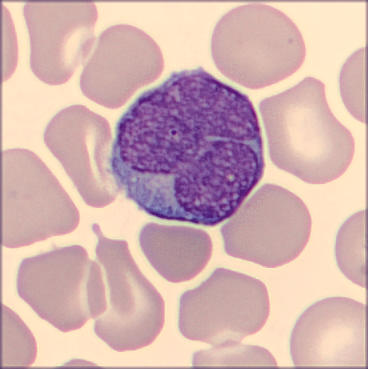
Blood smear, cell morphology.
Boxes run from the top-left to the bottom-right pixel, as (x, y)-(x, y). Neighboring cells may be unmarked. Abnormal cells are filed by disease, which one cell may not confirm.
Monocyte: (108, 68)-(265, 228)